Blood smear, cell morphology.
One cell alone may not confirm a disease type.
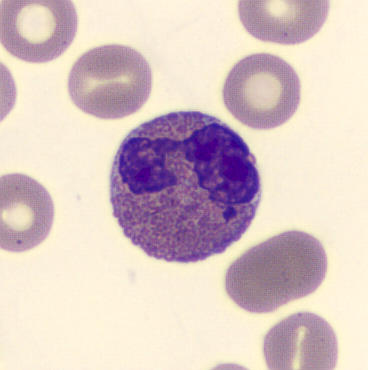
The cell is an eosinophil.